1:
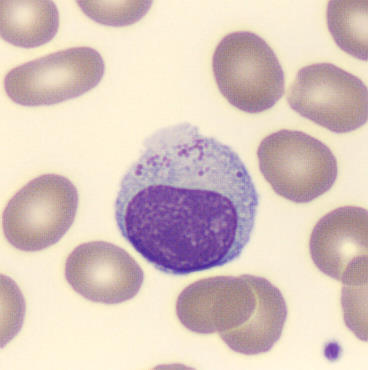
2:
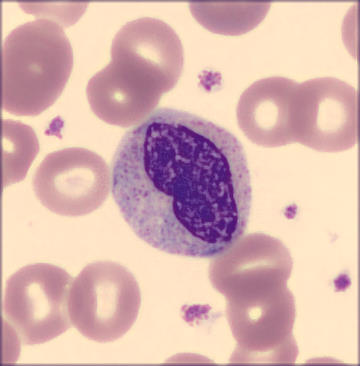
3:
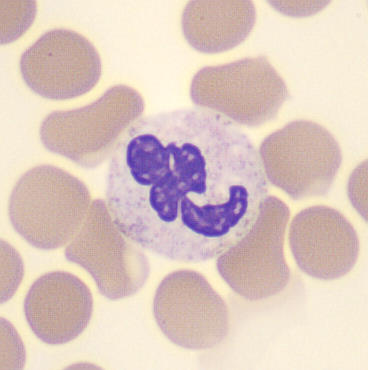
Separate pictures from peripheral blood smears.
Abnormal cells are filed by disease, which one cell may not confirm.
1: large granular lymphocyte
2: metamyelocyte
3: neutrophil